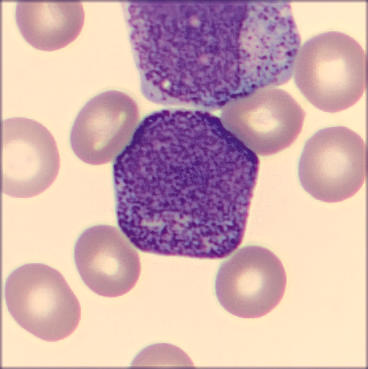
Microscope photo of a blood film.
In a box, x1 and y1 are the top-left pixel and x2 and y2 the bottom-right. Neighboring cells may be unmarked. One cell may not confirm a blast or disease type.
x1=110 y1=104 x2=260 y2=259: myelocyte
x1=136 y1=0 x2=298 y2=94: myelocyte